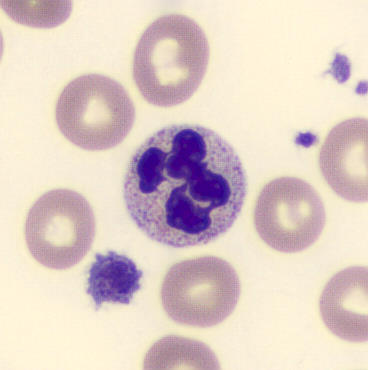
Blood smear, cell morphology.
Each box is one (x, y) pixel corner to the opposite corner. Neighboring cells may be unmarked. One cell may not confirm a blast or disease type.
(122, 120) to (249, 249): neutrophil